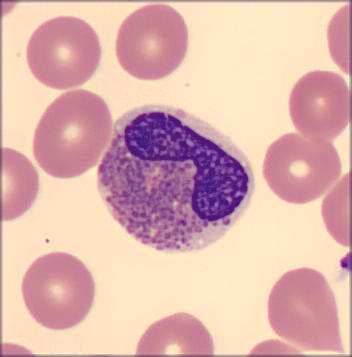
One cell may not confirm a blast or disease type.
Microscope photo of a blood film.
Classified as an eosinophil.